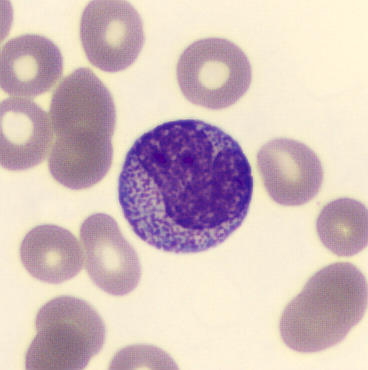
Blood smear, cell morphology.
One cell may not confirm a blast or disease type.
Metamyelocyte.